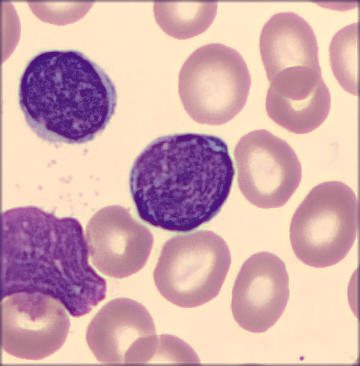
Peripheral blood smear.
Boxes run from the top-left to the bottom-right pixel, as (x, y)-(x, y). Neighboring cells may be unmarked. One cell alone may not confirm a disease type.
3 cells are marked: chronic lymphocytic leukemia cell (3).
Chronic lymphocytic leukemia cell: (0, 211)-(111, 310)
Chronic lymphocytic leukemia cell: (16, 46)-(117, 146)
Chronic lymphocytic leukemia cell: (127, 132)-(234, 232)